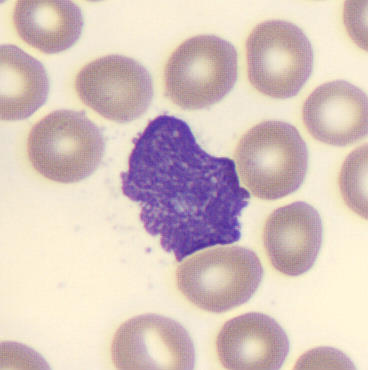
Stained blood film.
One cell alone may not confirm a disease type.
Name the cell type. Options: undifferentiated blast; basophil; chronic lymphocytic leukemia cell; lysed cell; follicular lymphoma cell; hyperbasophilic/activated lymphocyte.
Lysed cell.